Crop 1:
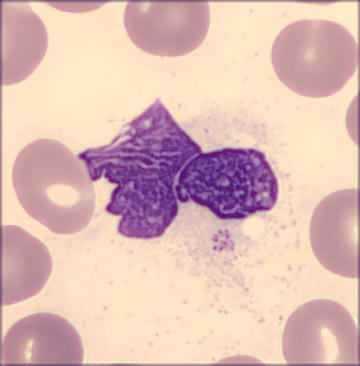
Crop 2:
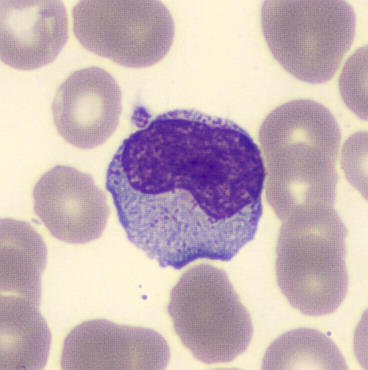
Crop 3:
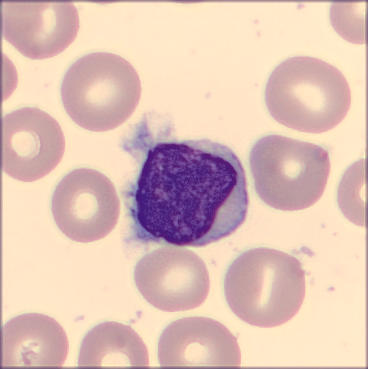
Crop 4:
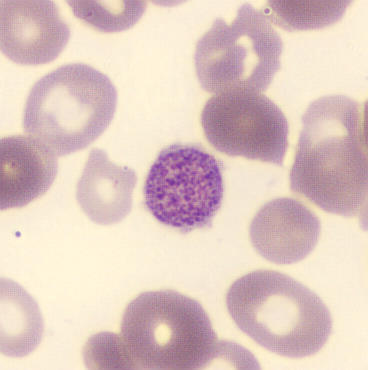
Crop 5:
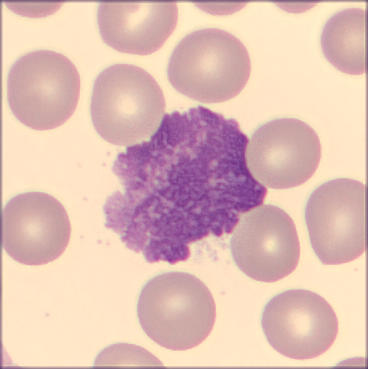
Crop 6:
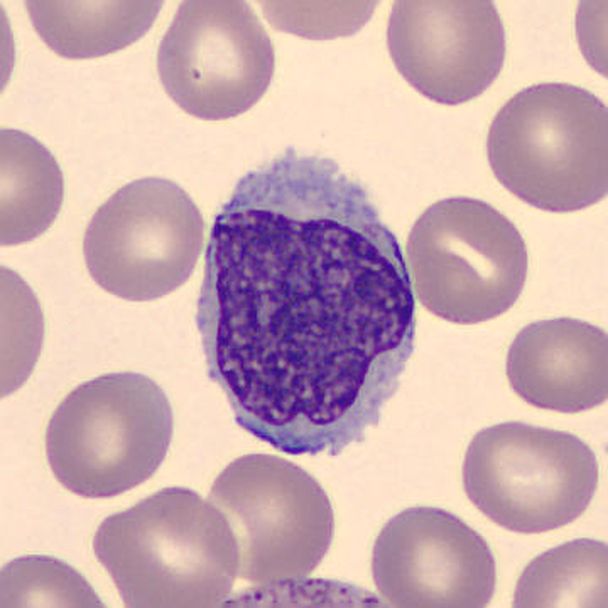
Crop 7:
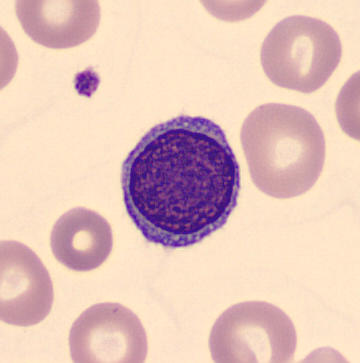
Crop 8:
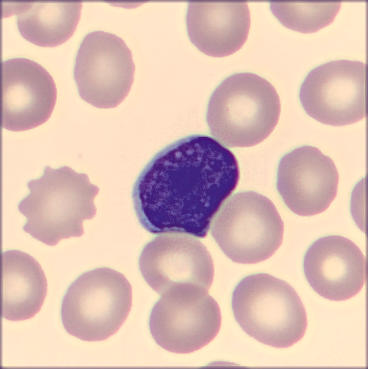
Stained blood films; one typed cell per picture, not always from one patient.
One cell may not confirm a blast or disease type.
Crop 1: lysed cell
Crop 2: hyperbasophilic/activated lymphocyte
Crop 3: chronic lymphocytic leukemia cell
Crop 4: giant platelet
Crop 5: lysed cell
Crop 6: marginal zone lymphoma cell
Crop 7: marginal zone lymphoma cell
Crop 8: chronic lymphocytic leukemia cell